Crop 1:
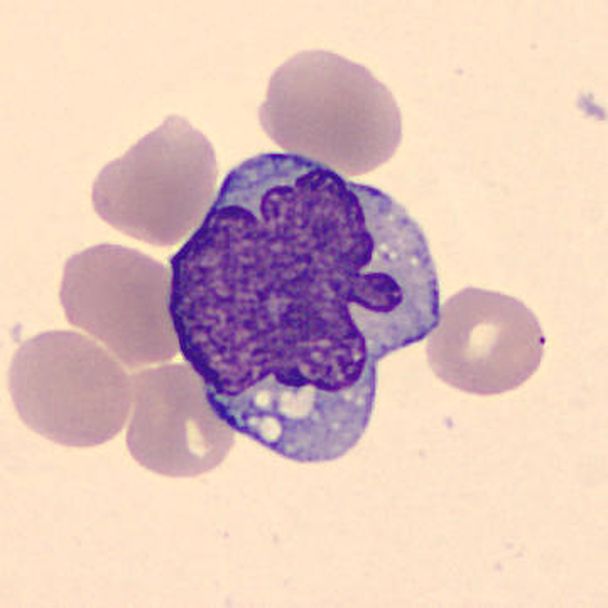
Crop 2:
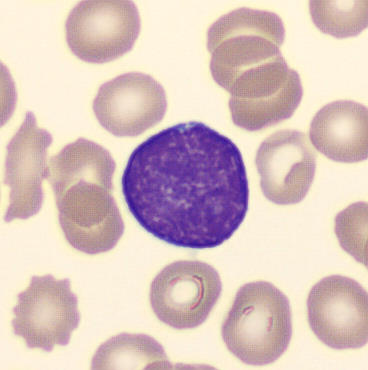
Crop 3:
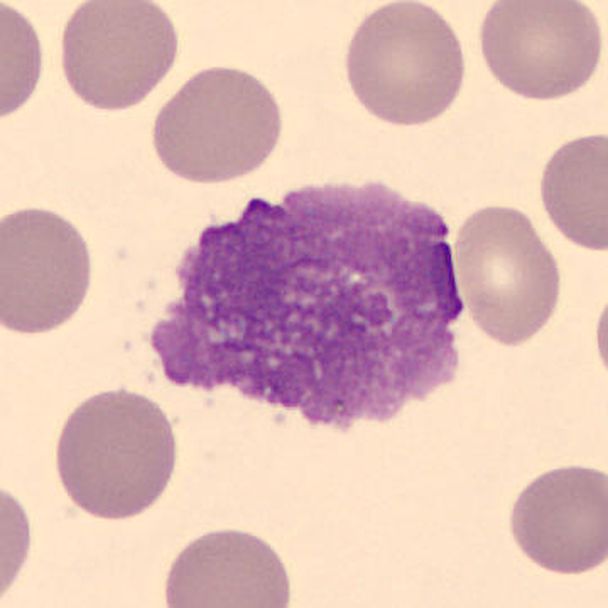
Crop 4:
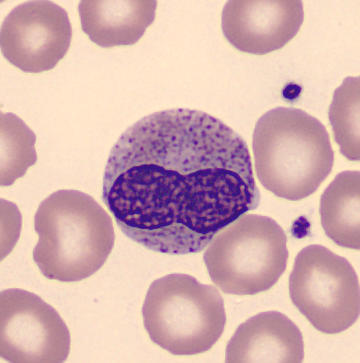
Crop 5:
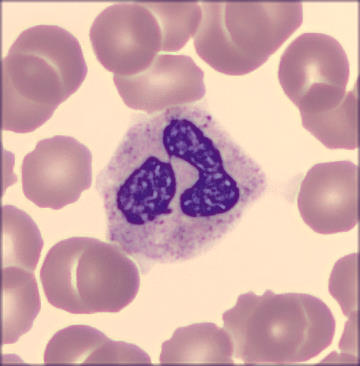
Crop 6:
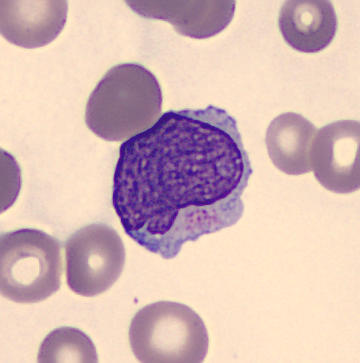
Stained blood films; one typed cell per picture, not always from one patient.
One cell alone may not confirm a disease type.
Crop 1: monoblast
Crop 2: mantle cell lymphoma cell
Crop 3: lysed cell
Crop 4: metamyelocyte
Crop 5: neutrophil
Crop 6: lymphoblast